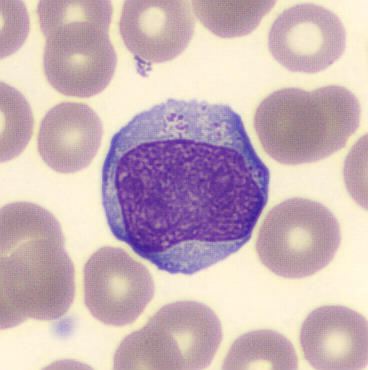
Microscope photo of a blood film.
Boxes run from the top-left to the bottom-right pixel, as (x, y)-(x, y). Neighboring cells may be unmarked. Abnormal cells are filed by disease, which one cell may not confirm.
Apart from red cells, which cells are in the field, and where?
Hyperbasophilic/activated lymphocyte: (98, 97)-(271, 277)